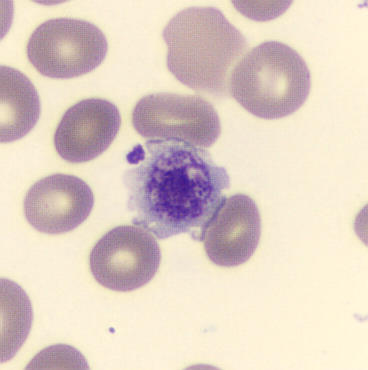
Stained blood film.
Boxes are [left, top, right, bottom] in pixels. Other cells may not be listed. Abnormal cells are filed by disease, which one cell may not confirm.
[122, 137, 228, 240]: giant platelet